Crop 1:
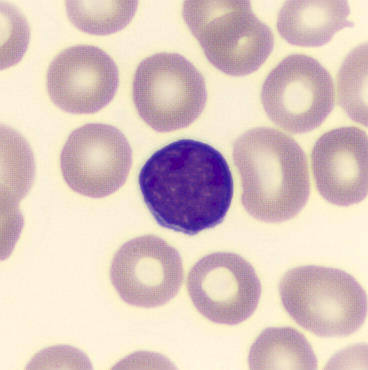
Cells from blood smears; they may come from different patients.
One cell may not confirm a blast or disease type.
Marginal zone lymphoma cell.
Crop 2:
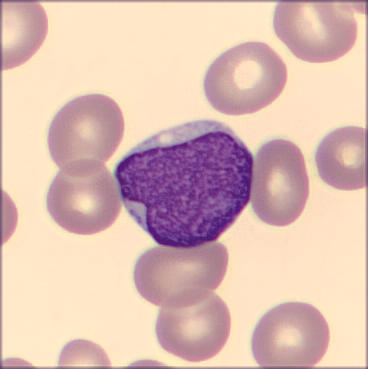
Lymphoblast.
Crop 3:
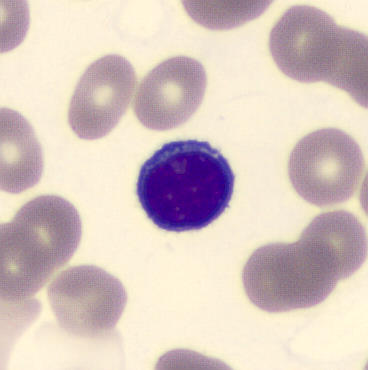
Lymphocyte.
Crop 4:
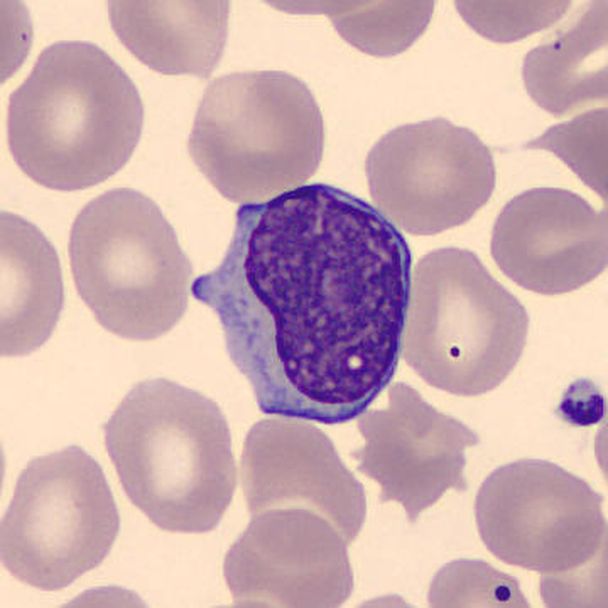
Marginal zone lymphoma cell.
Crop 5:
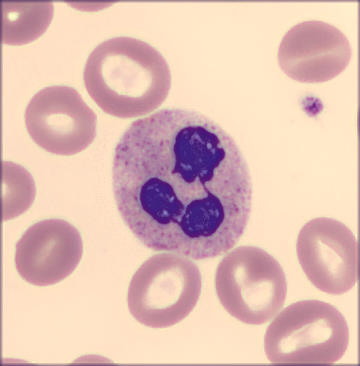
Neutrophil.
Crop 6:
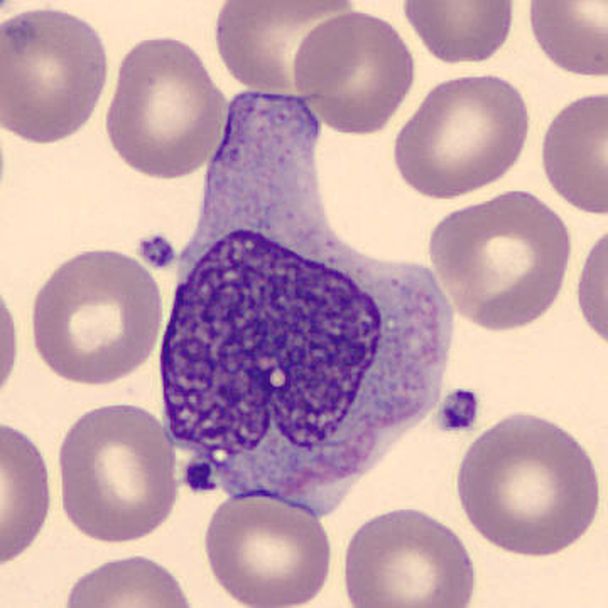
Monocyte.
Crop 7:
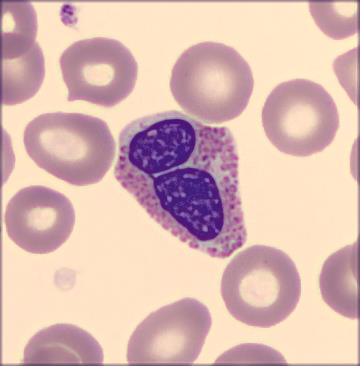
Eosinophil.
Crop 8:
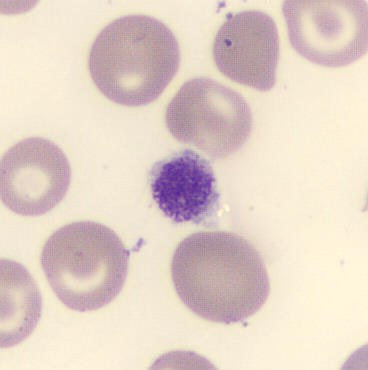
Giant platelet.